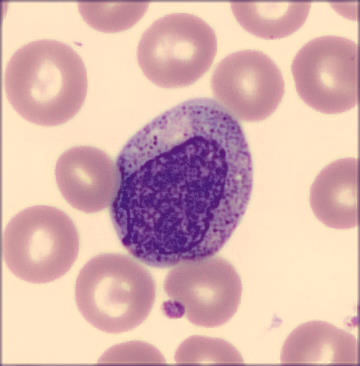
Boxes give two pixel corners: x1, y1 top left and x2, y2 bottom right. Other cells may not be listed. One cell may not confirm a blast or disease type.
Blood smear, cell morphology.
Myelocyte: x1=107 y1=99 x2=255 y2=268